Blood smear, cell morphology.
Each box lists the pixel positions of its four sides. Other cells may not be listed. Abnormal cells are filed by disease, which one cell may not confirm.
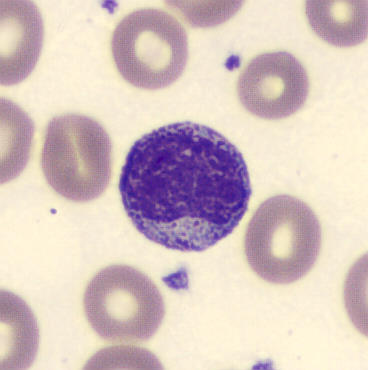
left=116, top=118, right=255, bottom=254: myelocyte